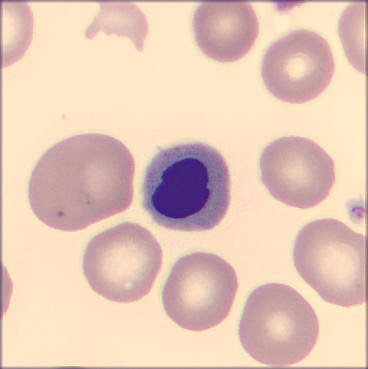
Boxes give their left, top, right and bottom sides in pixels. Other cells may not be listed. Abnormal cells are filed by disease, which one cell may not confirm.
Blood smear, cell morphology.
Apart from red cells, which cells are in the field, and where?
Erythroblast: left=140, top=139, right=231, bottom=233